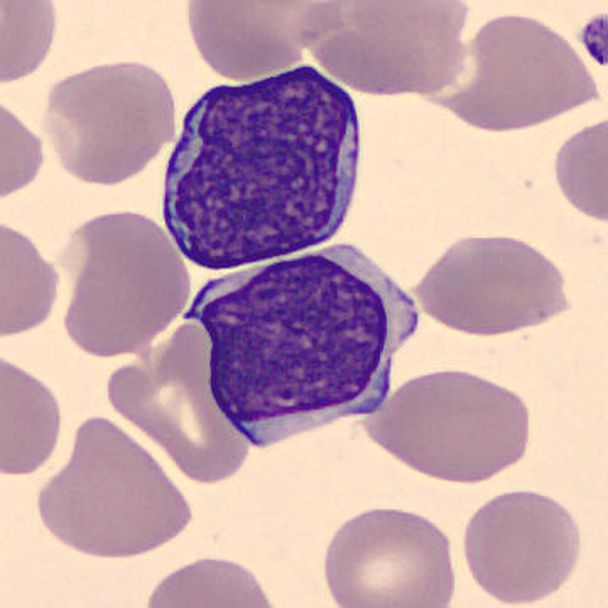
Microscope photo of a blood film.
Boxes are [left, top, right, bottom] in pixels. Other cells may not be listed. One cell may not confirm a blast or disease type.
Marginal zone lymphoma cell: [163, 70, 361, 273]
Marginal zone lymphoma cell: [191, 242, 417, 448]